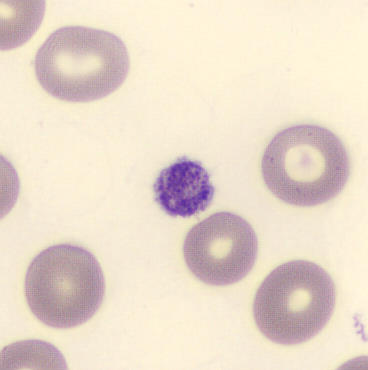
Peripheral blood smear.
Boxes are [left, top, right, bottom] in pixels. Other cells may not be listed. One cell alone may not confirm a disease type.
Giant platelet: [151, 147, 221, 234]